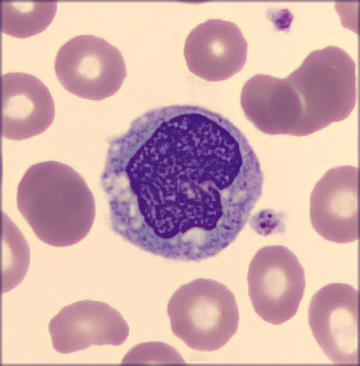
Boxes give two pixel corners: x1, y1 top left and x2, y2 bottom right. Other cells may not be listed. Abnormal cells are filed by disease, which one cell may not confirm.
Peripheral blood smear.
x1=99 y1=104 x2=262 y2=263: monocyte